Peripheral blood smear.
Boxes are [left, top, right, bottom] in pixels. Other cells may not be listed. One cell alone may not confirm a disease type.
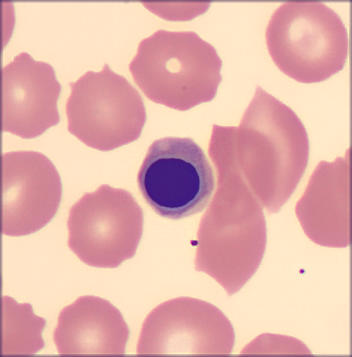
Erythroblast: [137, 138, 216, 219]